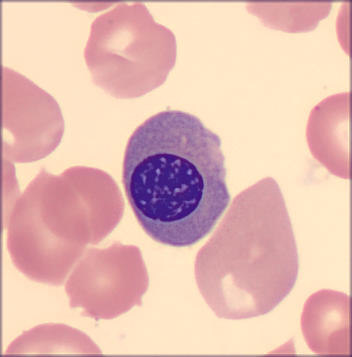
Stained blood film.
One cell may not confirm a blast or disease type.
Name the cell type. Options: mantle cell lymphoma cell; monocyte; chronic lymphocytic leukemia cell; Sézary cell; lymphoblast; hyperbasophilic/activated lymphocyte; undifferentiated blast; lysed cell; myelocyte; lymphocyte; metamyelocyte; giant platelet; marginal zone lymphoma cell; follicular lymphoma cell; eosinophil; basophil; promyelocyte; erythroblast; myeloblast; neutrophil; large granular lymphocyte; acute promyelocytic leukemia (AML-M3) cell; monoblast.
This is an erythroblast.